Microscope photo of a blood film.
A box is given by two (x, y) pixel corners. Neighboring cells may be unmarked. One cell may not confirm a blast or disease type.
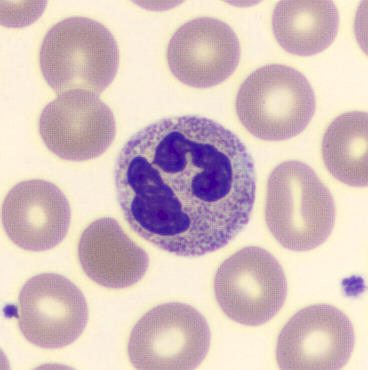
Neutrophil: (112, 111)-(259, 260)